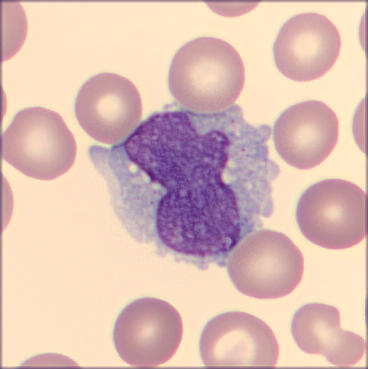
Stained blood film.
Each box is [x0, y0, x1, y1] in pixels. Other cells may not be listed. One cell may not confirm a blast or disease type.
Monocyte: [93, 99, 278, 271]